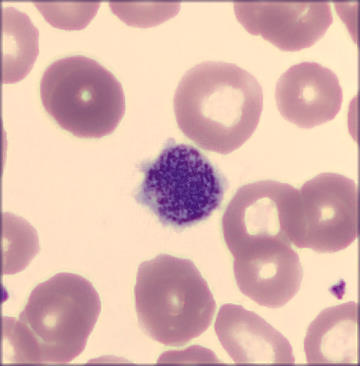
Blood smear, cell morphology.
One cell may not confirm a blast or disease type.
Giant platelet.